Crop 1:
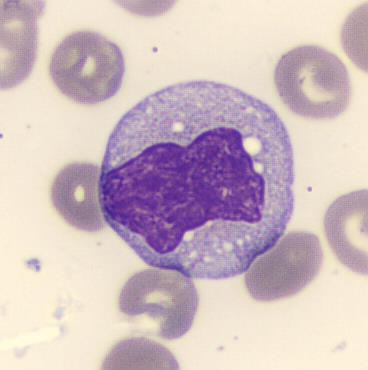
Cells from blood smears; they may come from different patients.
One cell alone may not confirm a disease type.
Monocyte.
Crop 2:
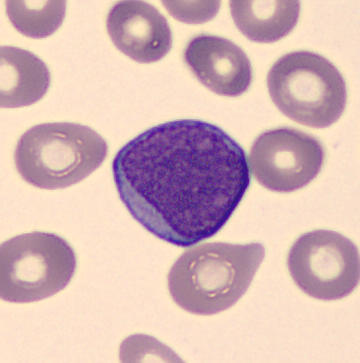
Undifferentiated blast.
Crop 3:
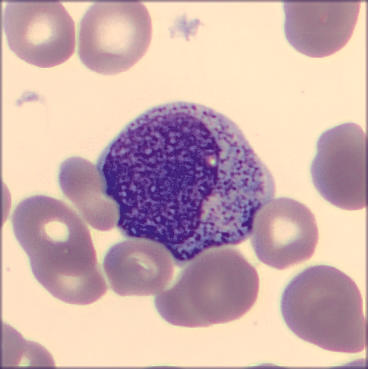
Myelocyte.
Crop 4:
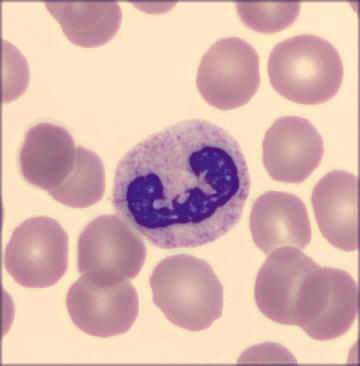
Neutrophil.
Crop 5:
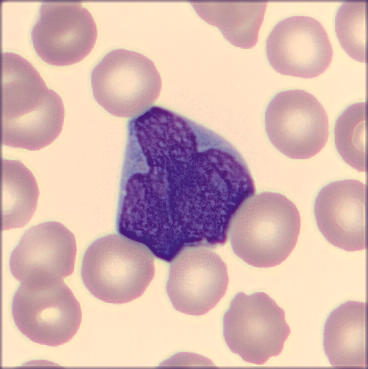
Lymphoblast.
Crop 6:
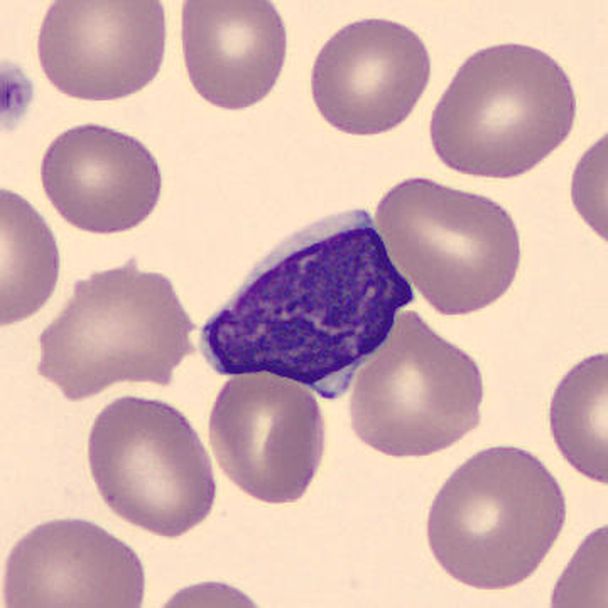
Chronic lymphocytic leukemia cell.